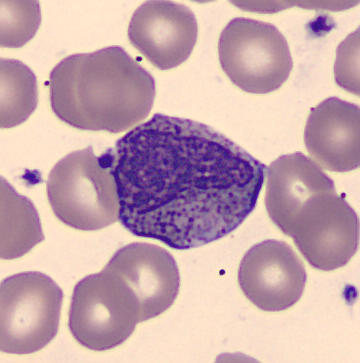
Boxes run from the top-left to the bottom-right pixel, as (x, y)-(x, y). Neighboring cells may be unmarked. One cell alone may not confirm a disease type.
Microscope photo of a blood film.
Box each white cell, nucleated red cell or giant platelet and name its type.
Myelocyte: (102, 111)-(266, 252)